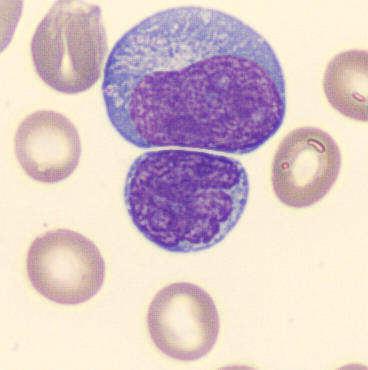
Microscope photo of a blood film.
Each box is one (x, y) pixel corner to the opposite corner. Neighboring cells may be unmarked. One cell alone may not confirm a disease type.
Hyperbasophilic/activated lymphocyte: (100, 2) to (290, 162)
Hyperbasophilic/activated lymphocyte: (117, 137) to (231, 233)